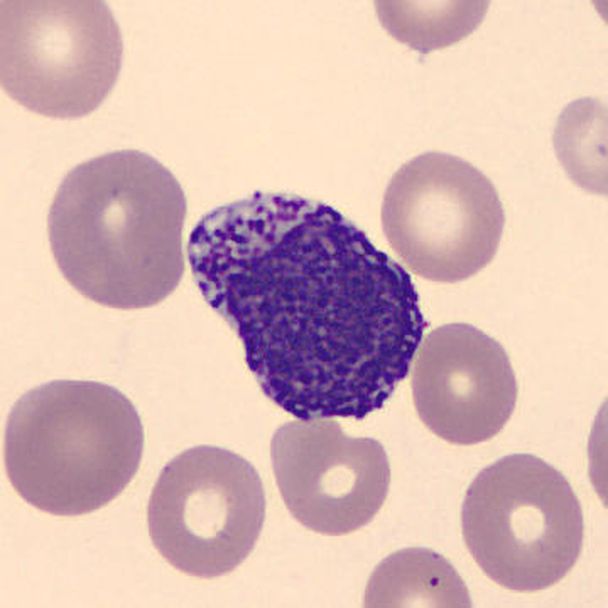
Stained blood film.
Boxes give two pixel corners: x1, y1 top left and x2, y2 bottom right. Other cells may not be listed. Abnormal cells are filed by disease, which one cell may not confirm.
x1=188 y1=189 x2=427 y2=428: basophil